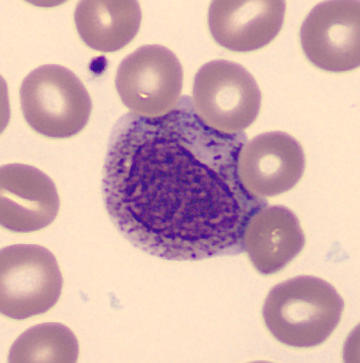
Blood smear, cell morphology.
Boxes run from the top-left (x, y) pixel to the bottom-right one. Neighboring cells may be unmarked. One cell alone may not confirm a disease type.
(100, 96) to (263, 264): myelocyte